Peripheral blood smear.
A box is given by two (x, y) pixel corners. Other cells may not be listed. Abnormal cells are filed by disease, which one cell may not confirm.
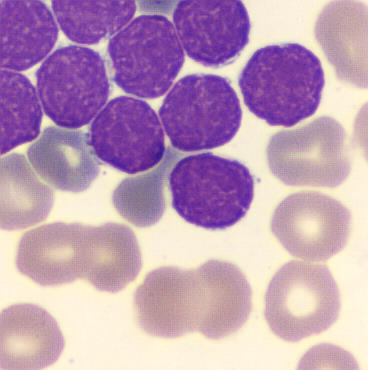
4 cells are marked: follicular lymphoma cell (4).
Follicular lymphoma cell: (69, 80)-(166, 162)
Follicular lymphoma cell: (156, 51)-(233, 145)
Follicular lymphoma cell: (163, 143)-(270, 230)
Follicular lymphoma cell: (243, 22)-(330, 129)